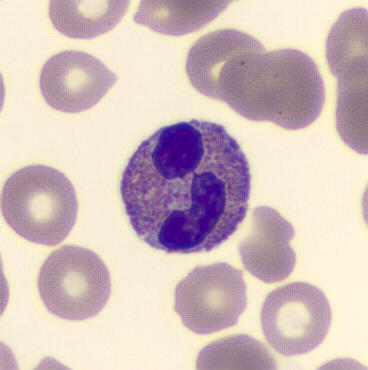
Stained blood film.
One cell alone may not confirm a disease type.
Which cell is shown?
The cell is an eosinophil.